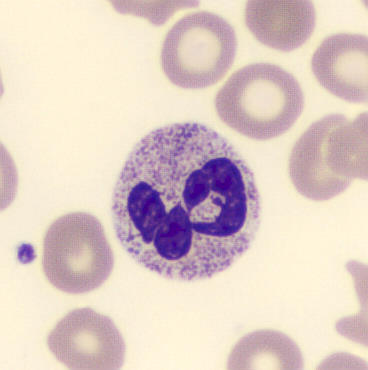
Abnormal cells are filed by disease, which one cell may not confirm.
Microscope photo of a blood film.
Cell type: neutrophil.